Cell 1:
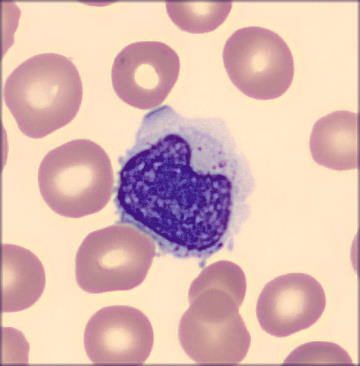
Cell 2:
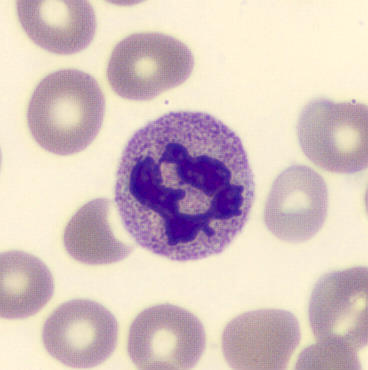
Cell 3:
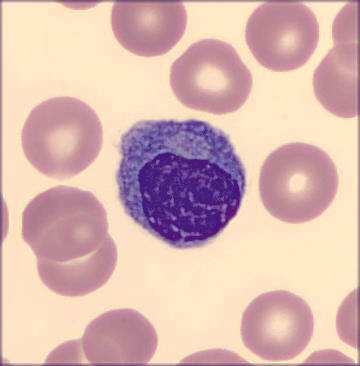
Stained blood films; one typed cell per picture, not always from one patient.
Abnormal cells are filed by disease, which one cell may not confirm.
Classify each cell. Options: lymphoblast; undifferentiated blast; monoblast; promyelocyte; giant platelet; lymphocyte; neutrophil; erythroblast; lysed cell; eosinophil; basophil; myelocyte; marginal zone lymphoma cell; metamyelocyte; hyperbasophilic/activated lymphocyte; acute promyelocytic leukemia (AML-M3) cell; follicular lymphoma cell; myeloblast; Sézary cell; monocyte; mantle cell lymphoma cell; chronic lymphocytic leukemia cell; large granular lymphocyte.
Cell 1: large granular lymphocyte
Cell 2: neutrophil
Cell 3: hyperbasophilic/activated lymphocyte